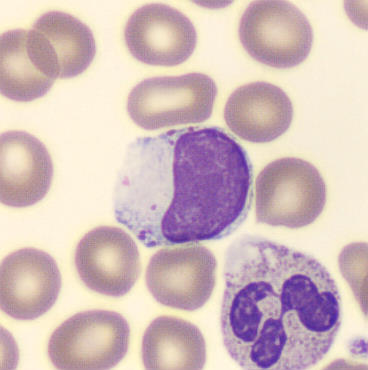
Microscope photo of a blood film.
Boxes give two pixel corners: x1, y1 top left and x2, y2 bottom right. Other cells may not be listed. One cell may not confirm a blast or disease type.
Large granular lymphocyte: x1=108 y1=124 x2=254 y2=247
Large granular lymphocyte: x1=219 y1=233 x2=343 y2=370